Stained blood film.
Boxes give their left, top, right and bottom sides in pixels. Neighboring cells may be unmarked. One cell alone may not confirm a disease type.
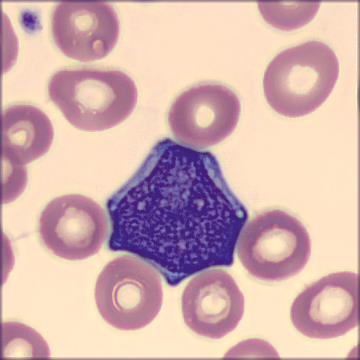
left=100, top=136, right=248, bottom=285: undifferentiated blast